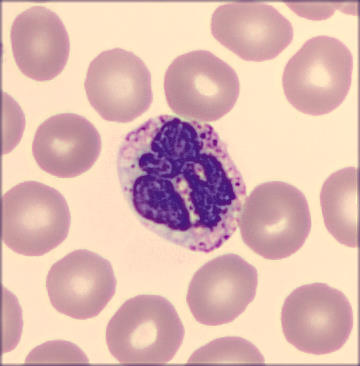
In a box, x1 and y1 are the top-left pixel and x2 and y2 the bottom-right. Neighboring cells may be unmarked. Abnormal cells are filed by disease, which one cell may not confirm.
Peripheral blood smear.
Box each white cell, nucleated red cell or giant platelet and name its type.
Basophil: x1=116 y1=114 x2=247 y2=255